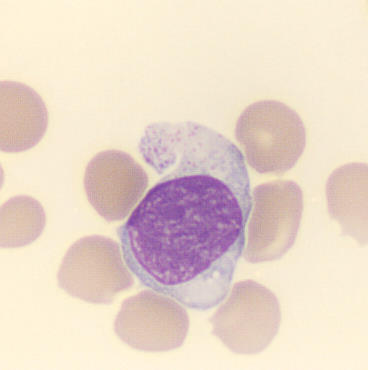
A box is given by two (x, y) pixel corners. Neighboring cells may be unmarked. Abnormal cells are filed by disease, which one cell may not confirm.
Peripheral blood smear.
Large granular lymphocyte: (117, 120)-(257, 313)